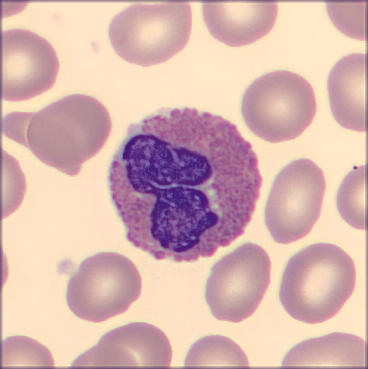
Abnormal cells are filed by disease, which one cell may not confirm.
Peripheral blood smear.
Classified as an eosinophil.